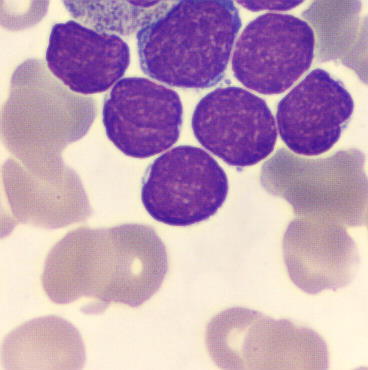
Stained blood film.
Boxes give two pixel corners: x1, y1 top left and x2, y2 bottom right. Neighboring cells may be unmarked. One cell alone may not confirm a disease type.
6 cells are marked: follicular lymphoma cell (6).
Follicular lymphoma cell: x1=44 y1=21 x2=131 y2=93
Follicular lymphoma cell: x1=106 y1=139 x2=237 y2=221
Follicular lymphoma cell: x1=135 y1=0 x2=240 y2=89
Follicular lymphoma cell: x1=175 y1=80 x2=274 y2=167
Follicular lymphoma cell: x1=233 y1=7 x2=315 y2=79
Follicular lymphoma cell: x1=275 y1=59 x2=357 y2=153